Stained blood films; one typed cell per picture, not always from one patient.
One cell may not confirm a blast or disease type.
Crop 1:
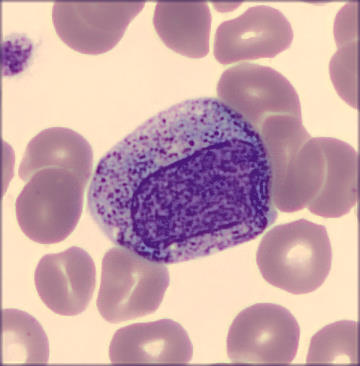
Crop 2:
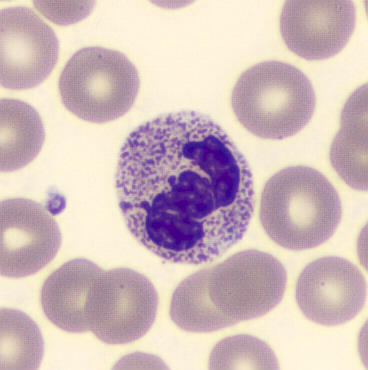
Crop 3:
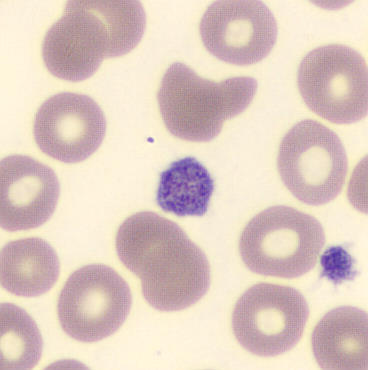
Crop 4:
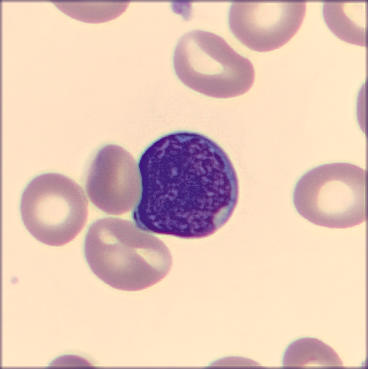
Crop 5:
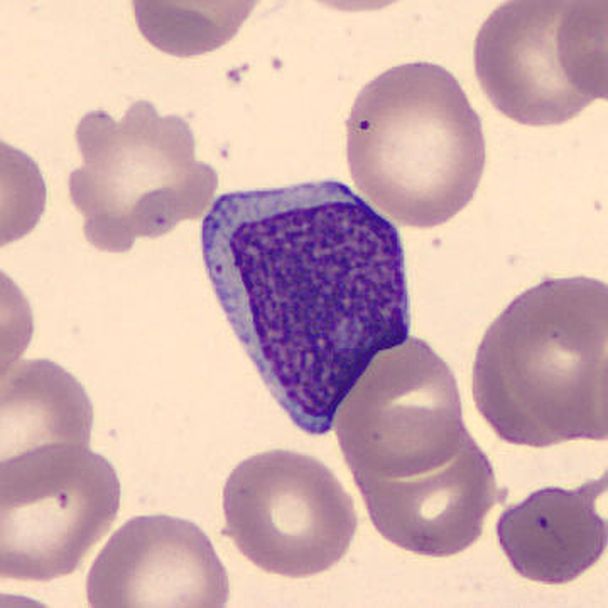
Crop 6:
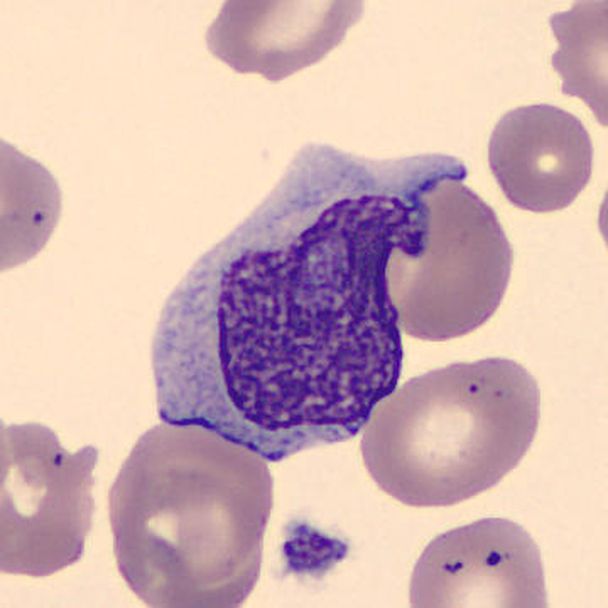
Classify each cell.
Crop 1: myelocyte
Crop 2: neutrophil
Crop 3: giant platelet
Crop 4: lymphoblast
Crop 5: undifferentiated blast
Crop 6: myeloblast